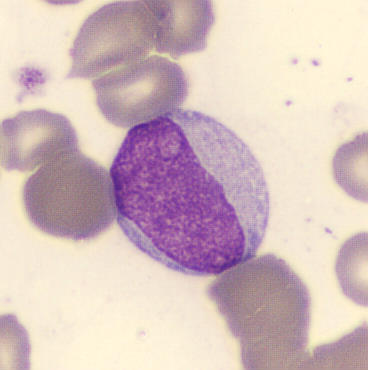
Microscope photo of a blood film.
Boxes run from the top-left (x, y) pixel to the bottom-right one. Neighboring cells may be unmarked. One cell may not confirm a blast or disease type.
Undifferentiated blast: (104, 106) to (274, 278)